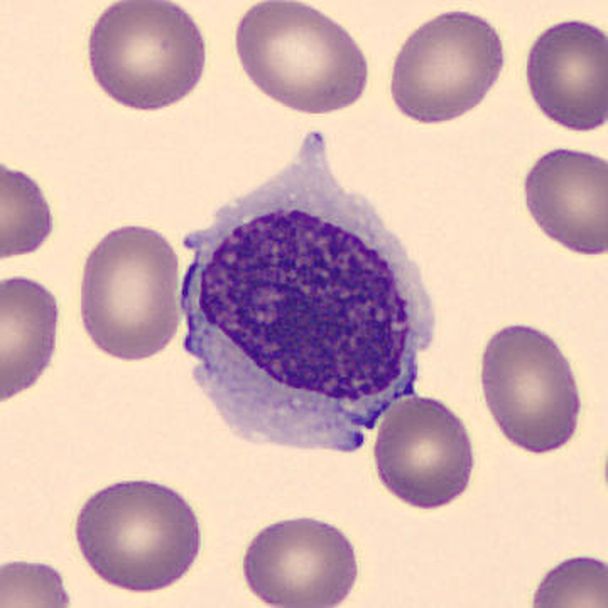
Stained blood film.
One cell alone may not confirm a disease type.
Marginal zone lymphoma cell.